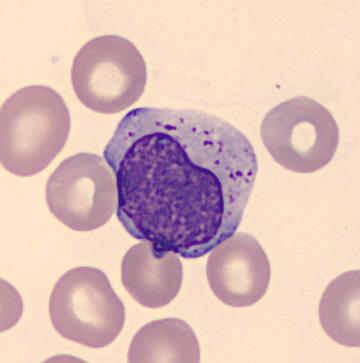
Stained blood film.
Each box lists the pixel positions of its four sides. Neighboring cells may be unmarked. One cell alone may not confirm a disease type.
left=103, top=107, right=258, bottom=260: large granular lymphocyte